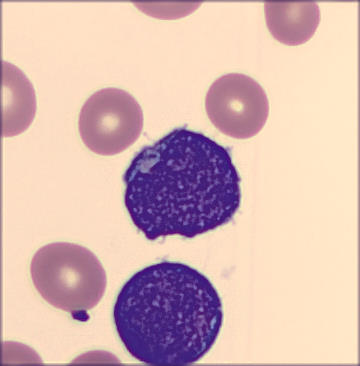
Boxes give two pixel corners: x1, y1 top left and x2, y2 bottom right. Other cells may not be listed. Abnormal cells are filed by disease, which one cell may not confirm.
Peripheral blood smear.
Lymphoblast: x1=111 y1=259 x2=224 y2=366
Lymphoblast: x1=121 y1=125 x2=243 y2=240